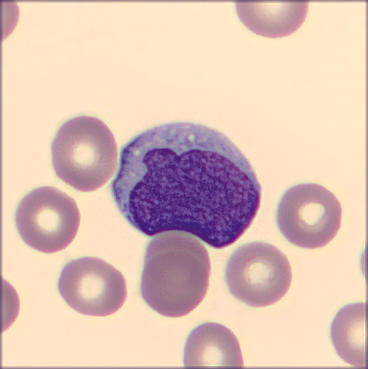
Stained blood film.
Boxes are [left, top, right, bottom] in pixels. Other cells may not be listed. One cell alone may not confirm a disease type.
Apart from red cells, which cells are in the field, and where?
Myeloblast: [109, 119, 261, 251]